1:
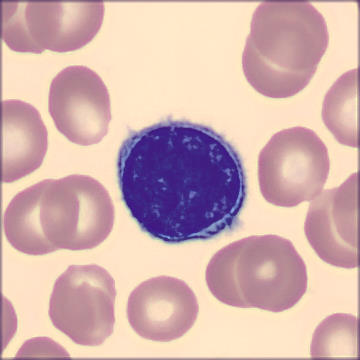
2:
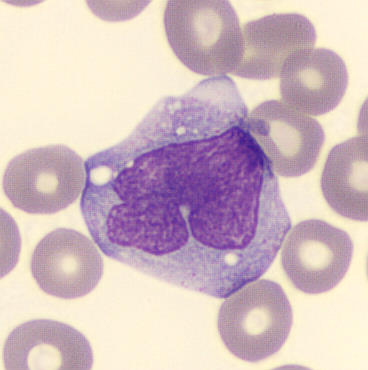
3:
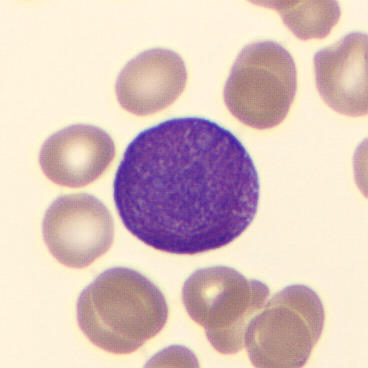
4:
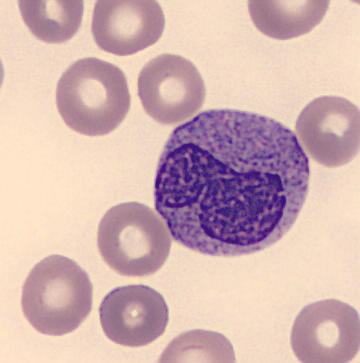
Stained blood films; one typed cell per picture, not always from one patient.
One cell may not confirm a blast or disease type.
1: Sézary cell
2: monocyte
3: acute promyelocytic leukemia (AML-M3) cell
4: metamyelocyte